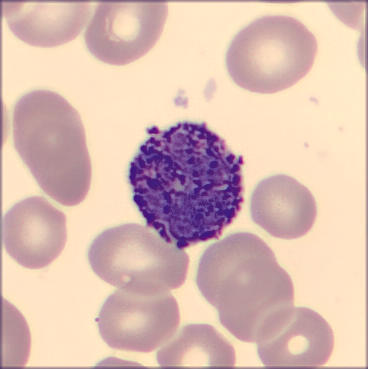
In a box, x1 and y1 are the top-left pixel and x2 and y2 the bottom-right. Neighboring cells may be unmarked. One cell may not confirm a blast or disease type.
Microscope photo of a blood film.
x1=125 y1=119 x2=245 y2=248: basophil